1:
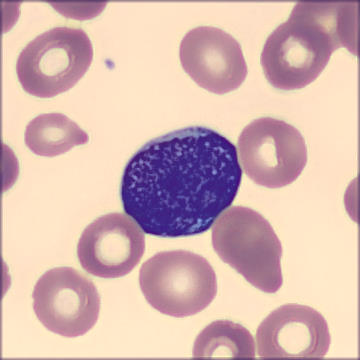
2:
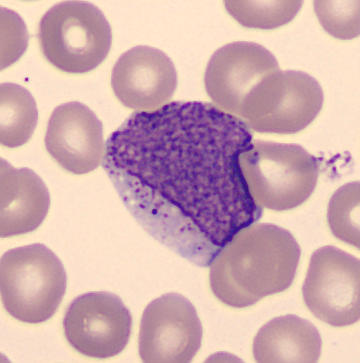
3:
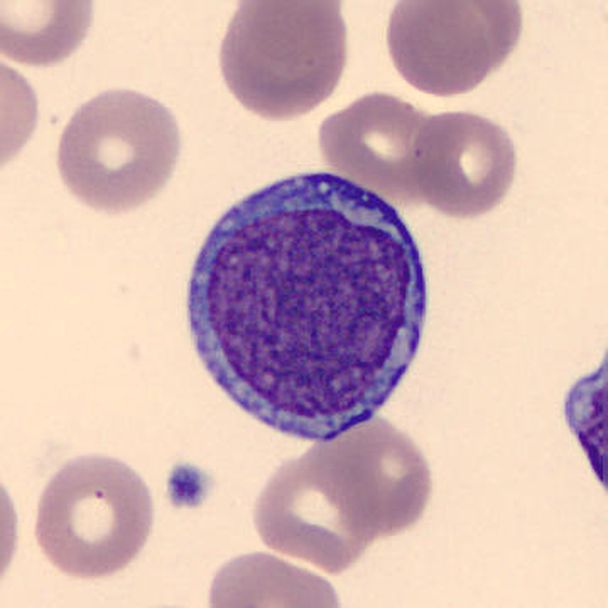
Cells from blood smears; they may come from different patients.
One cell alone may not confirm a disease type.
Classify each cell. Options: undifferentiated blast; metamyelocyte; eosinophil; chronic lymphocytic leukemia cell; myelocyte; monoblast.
1: undifferentiated blast
2: myelocyte
3: monoblast